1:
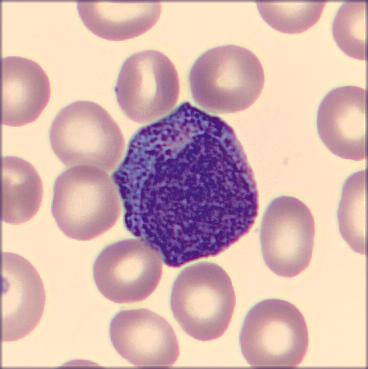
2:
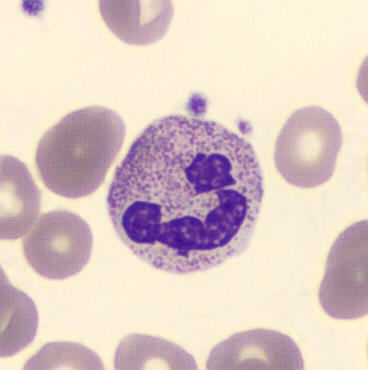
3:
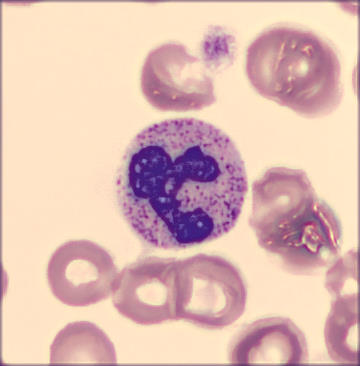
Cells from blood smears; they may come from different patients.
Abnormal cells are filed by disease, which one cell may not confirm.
1: myelocyte
2: neutrophil
3: neutrophil